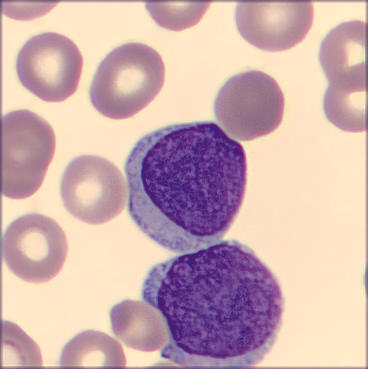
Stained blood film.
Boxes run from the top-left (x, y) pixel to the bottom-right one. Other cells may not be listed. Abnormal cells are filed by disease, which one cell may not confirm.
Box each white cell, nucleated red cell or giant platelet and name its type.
Undifferentiated blast: (121, 120) to (248, 253)
Myeloblast: (138, 238) to (285, 367)